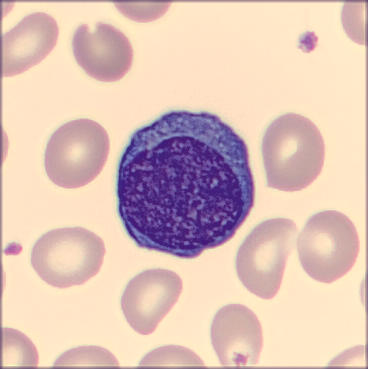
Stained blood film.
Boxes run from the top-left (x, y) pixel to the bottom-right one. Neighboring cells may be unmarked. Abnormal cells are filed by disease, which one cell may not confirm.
Hyperbasophilic/activated lymphocyte: (112, 106) to (256, 259)